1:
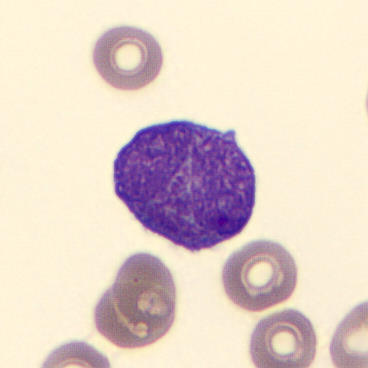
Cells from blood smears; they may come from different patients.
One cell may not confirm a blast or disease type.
Acute promyelocytic leukemia (AML-M3) cell.
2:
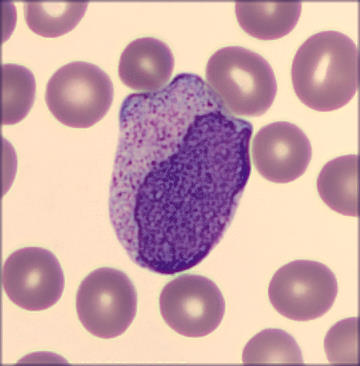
Myeloblast.
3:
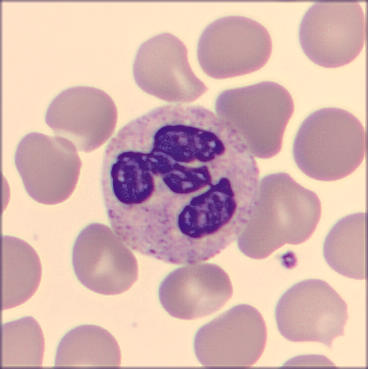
Neutrophil.
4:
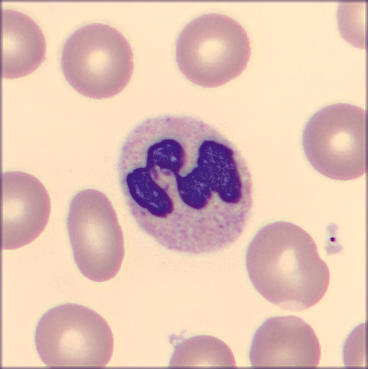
Neutrophil.